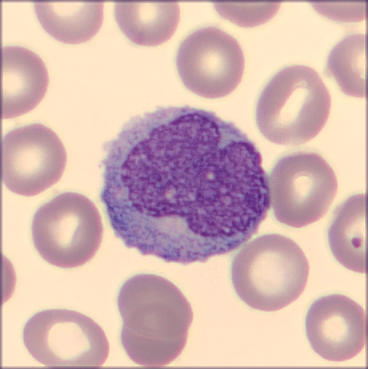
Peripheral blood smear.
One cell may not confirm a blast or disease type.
Classified as a monocyte.